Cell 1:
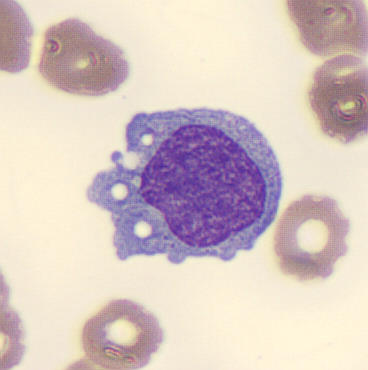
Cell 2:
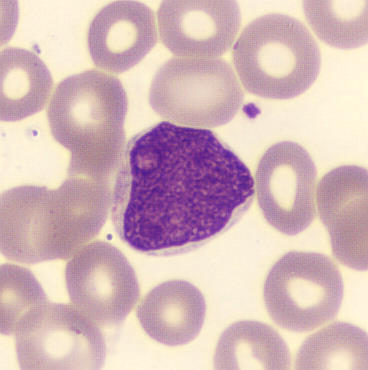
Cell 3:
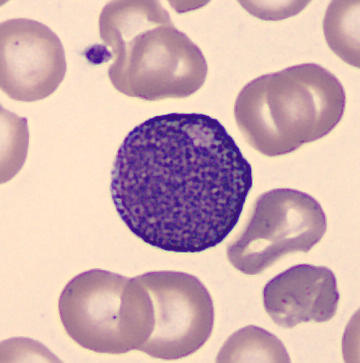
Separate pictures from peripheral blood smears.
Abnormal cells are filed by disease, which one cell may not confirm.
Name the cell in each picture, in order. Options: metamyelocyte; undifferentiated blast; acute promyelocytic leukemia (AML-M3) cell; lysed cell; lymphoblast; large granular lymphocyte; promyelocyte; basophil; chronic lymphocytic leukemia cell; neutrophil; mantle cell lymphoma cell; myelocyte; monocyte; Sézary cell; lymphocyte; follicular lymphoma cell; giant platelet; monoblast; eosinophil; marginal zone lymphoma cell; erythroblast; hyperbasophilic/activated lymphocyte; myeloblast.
Cell 1: monoblast
Cell 2: myeloblast
Cell 3: myeloblast